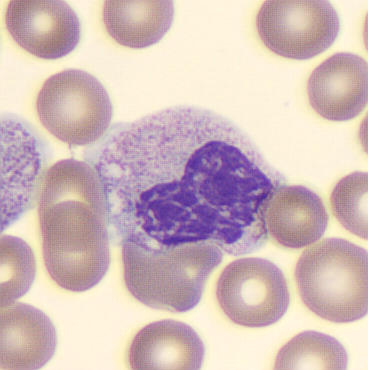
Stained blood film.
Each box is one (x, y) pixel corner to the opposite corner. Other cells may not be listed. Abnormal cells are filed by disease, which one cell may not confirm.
(0, 108) to (45, 242): metamyelocyte
(95, 100) to (281, 264): metamyelocyte